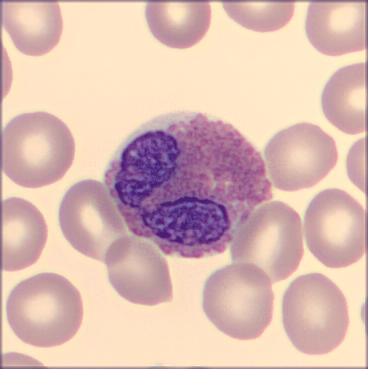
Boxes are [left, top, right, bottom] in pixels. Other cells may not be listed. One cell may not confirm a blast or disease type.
Microscope photo of a blood film.
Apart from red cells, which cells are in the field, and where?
Eosinophil: [104, 107, 270, 258]